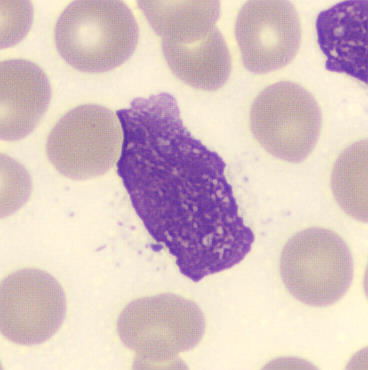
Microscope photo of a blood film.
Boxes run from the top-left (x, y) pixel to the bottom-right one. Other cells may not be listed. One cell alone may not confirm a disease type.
(114, 90) to (255, 285): lysed cell